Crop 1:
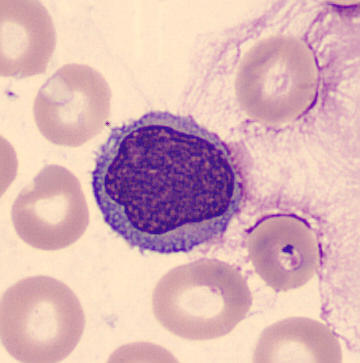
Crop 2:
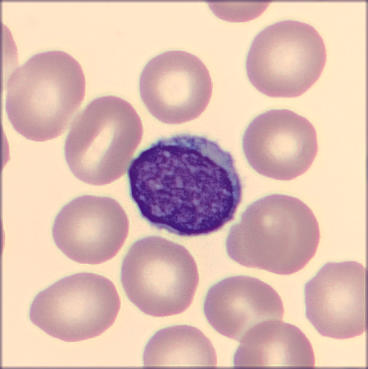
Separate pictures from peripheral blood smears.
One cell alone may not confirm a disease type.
Crop 1: marginal zone lymphoma cell
Crop 2: lymphocyte